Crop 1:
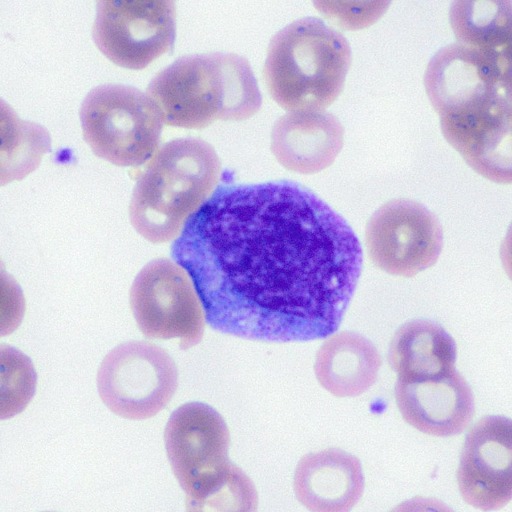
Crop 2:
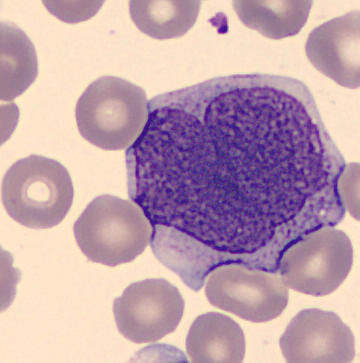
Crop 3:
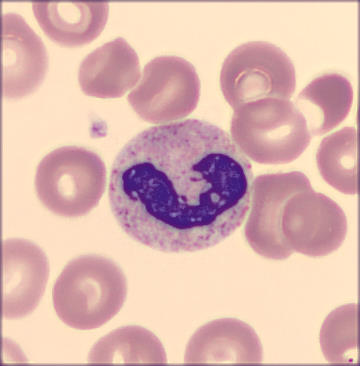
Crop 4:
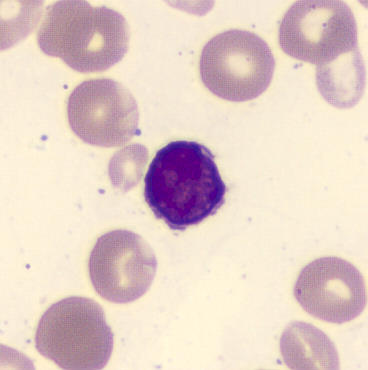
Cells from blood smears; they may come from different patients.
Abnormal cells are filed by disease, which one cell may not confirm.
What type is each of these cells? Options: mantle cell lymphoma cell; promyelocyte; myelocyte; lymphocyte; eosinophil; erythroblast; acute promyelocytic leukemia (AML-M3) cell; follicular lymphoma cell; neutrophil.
Crop 1: promyelocyte
Crop 2: acute promyelocytic leukemia (AML-M3) cell
Crop 3: neutrophil
Crop 4: lymphocyte